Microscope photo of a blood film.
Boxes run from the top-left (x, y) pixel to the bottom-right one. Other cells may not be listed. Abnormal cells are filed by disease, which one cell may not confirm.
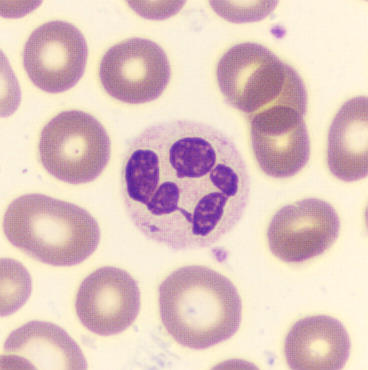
Neutrophil: (120, 116) to (252, 252)